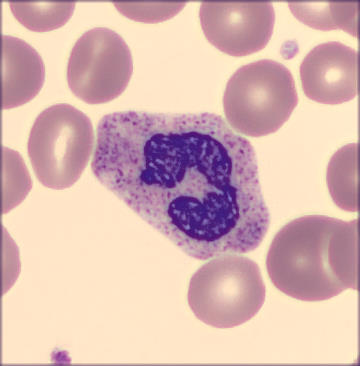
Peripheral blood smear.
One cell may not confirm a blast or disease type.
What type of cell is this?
Neutrophil.